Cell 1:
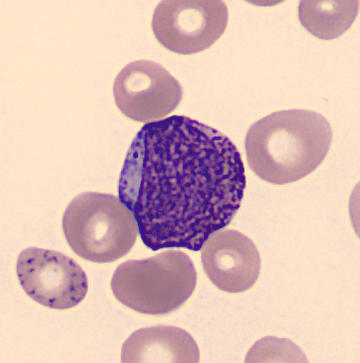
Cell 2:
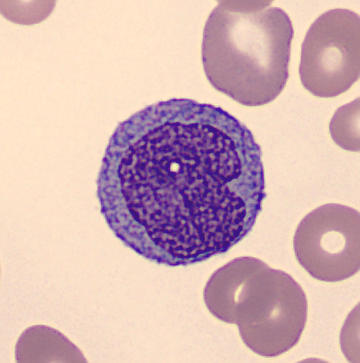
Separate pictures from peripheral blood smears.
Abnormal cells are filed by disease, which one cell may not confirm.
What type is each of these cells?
Cell 1: myelocyte
Cell 2: monoblast